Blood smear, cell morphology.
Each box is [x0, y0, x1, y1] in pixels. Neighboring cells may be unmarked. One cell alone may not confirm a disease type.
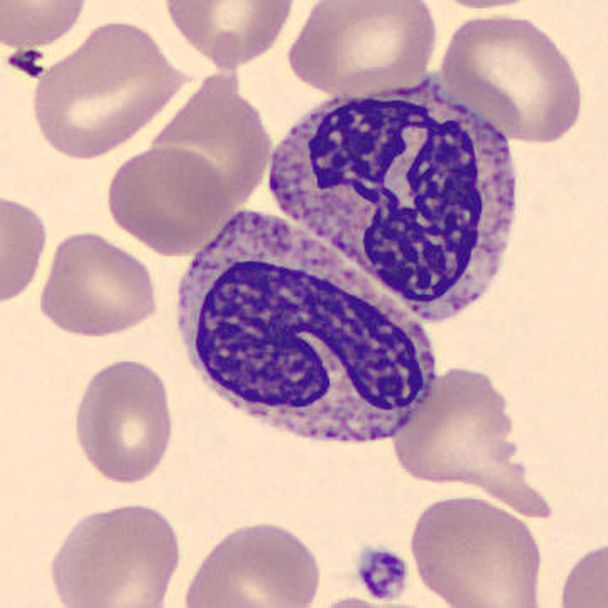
Neutrophil: [175, 207, 436, 445]
Neutrophil: [267, 71, 519, 326]